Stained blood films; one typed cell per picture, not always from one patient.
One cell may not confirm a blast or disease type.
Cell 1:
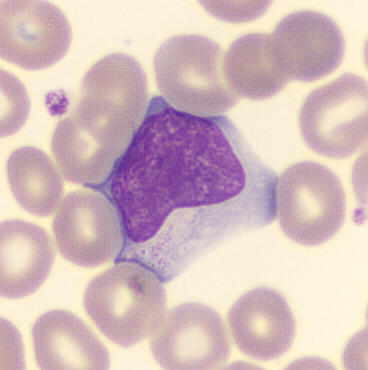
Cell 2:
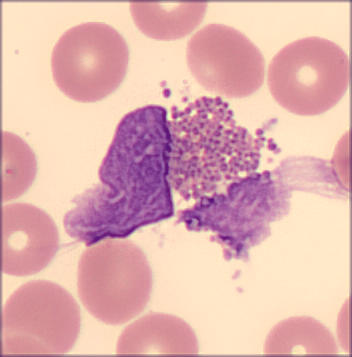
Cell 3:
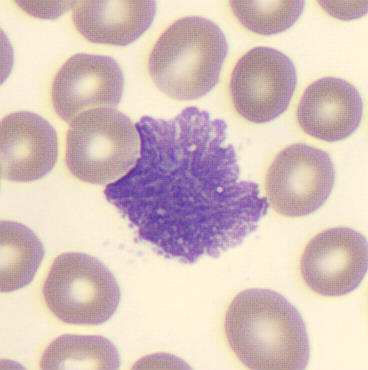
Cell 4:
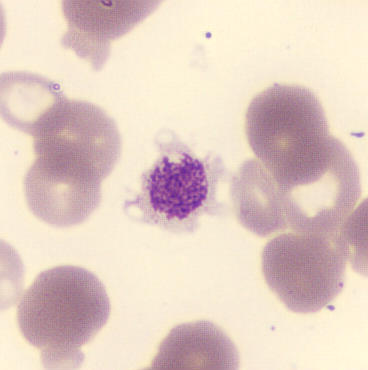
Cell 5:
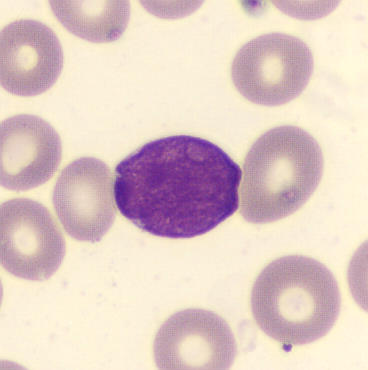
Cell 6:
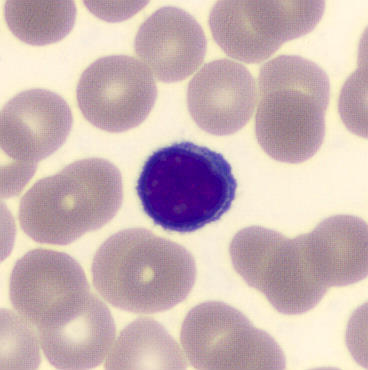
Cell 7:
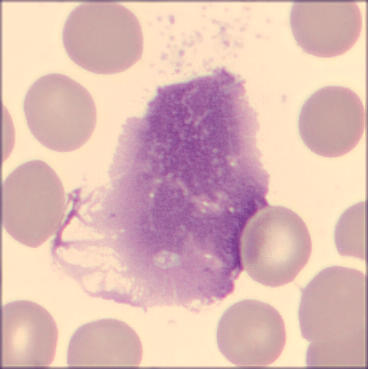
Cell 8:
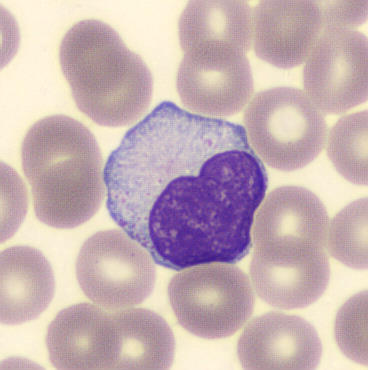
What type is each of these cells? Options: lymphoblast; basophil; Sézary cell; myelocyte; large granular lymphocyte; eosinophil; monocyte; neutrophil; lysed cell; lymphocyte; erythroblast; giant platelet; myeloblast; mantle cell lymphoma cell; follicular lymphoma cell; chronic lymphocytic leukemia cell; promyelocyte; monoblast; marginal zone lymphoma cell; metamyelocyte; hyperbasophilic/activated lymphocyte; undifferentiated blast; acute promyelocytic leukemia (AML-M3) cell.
Cell 1: hyperbasophilic/activated lymphocyte
Cell 2: eosinophil
Cell 3: lysed cell
Cell 4: giant platelet
Cell 5: mantle cell lymphoma cell
Cell 6: lymphocyte
Cell 7: lysed cell
Cell 8: hyperbasophilic/activated lymphocyte